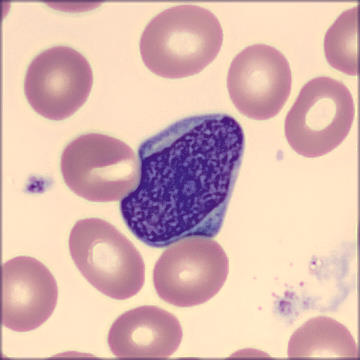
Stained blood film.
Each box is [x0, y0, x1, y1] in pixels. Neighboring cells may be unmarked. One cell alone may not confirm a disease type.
Undifferentiated blast: [120, 111, 247, 250]